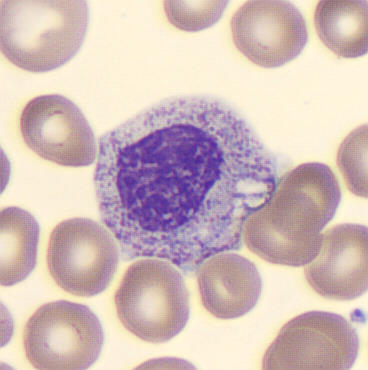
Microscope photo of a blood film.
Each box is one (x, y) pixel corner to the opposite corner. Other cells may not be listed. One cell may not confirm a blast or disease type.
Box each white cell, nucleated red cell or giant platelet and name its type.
Myelocyte: (91, 89) to (277, 272)